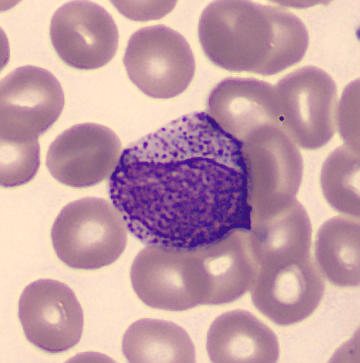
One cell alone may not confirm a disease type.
Stained blood film.
Cell type: myelocyte.